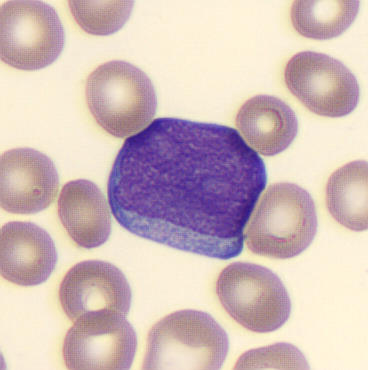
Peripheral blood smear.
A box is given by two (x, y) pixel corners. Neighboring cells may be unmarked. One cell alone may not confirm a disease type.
Myeloblast: (102, 114)-(269, 261)